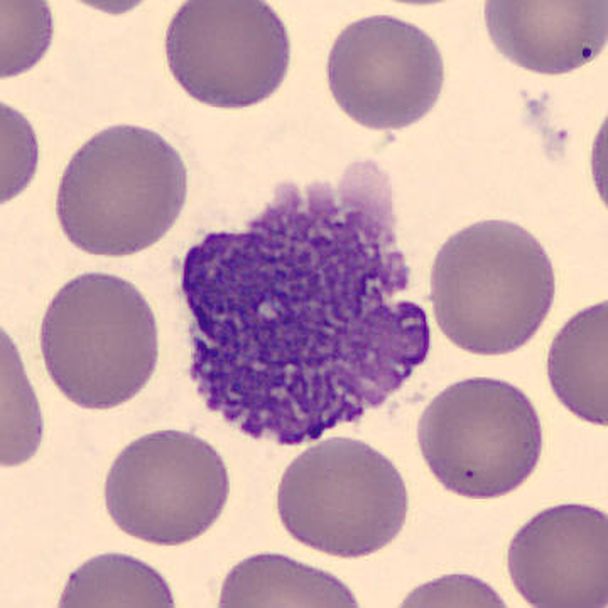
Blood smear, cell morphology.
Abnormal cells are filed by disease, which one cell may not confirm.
Cell type: lysed cell.